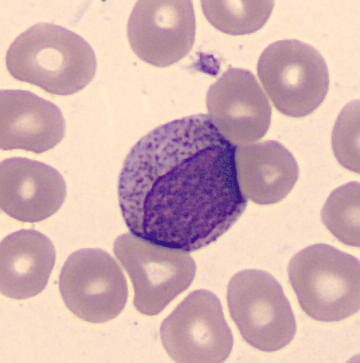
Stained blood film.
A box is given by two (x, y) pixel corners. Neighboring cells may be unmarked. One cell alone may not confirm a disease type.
Myelocyte: (114, 116)-(249, 255)